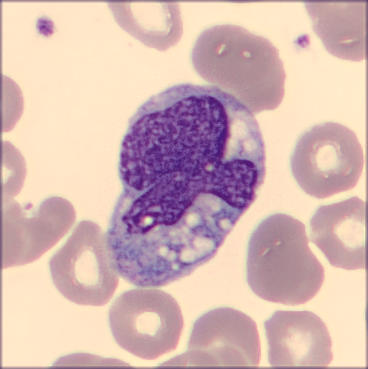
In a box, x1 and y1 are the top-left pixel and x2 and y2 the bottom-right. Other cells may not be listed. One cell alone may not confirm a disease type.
Microscope photo of a blood film.
x1=107 y1=81 x2=266 y2=289: monocyte